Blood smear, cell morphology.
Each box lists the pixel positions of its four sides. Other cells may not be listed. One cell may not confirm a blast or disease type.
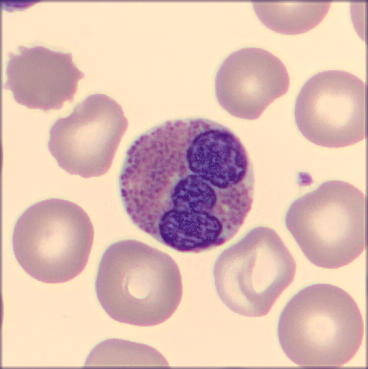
Eosinophil: left=0, top=1, right=64, bottom=13
Eosinophil: left=117, top=115, right=257, bottom=255